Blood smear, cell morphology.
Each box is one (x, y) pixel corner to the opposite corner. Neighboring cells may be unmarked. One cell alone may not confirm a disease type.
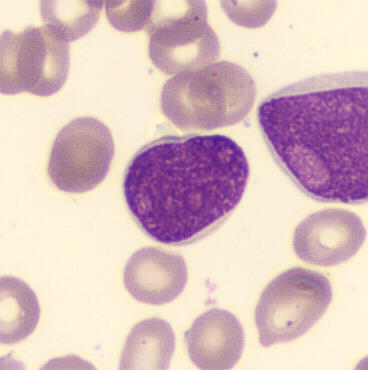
Lymphoblast: (121, 131) to (253, 248)
Lymphoblast: (256, 70) to (368, 205)